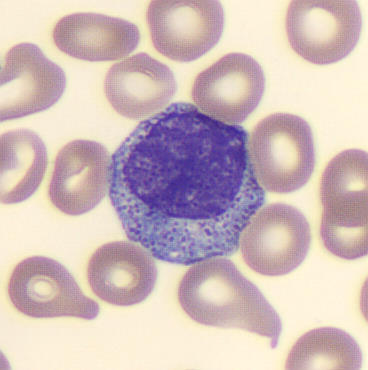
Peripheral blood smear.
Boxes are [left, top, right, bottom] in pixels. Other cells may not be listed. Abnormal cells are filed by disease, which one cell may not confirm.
[98, 97, 266, 267]: promyelocyte